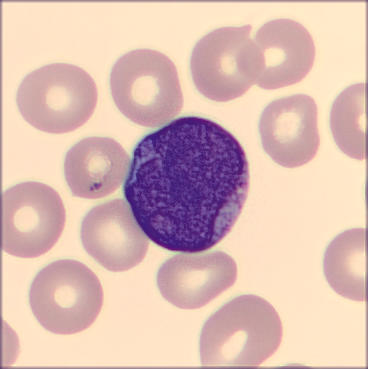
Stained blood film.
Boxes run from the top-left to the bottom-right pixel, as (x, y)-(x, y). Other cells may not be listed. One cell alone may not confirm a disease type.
Lymphoblast: (122, 114)-(252, 254)